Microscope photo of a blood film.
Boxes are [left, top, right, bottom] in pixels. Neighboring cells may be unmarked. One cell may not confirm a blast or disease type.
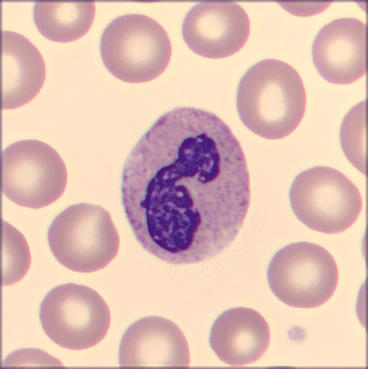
[119, 106, 254, 266]: neutrophil